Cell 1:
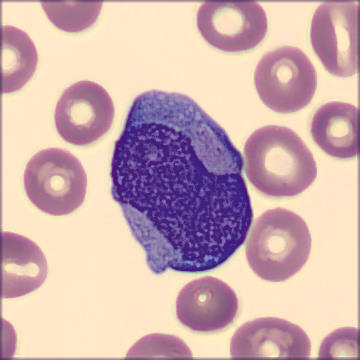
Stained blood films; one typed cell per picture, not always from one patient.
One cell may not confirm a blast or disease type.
Acute promyelocytic leukemia (AML-M3) cell.
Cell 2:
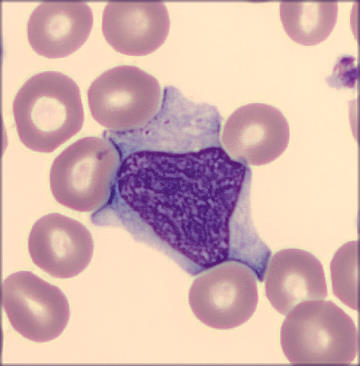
Hyperbasophilic/activated lymphocyte.
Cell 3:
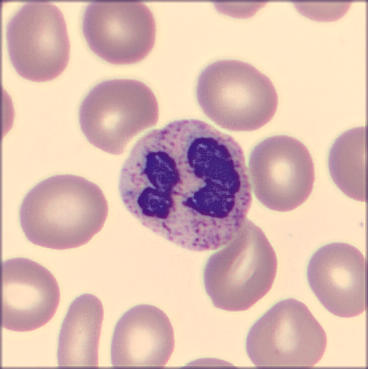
Neutrophil.